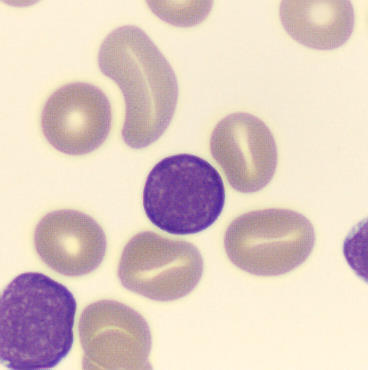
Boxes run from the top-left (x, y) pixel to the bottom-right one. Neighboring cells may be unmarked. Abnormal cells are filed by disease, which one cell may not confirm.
Peripheral blood smear.
Follicular lymphoma cell: (0, 246) to (73, 369)
Follicular lymphoma cell: (140, 152) to (225, 236)